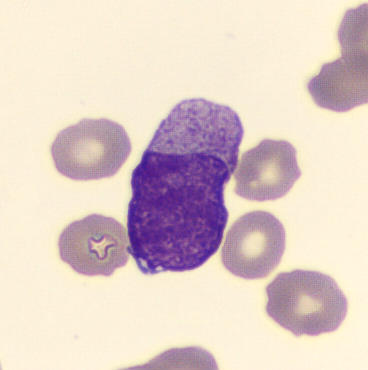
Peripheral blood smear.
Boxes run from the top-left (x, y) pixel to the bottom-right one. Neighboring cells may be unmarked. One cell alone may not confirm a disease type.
(126, 97) to (245, 276): acute promyelocytic leukemia (AML-M3) cell